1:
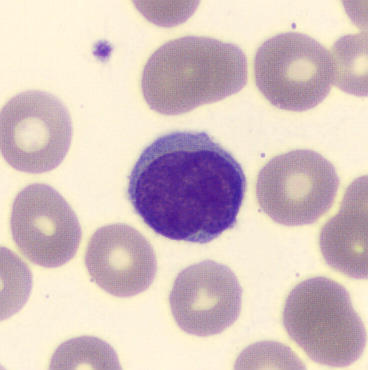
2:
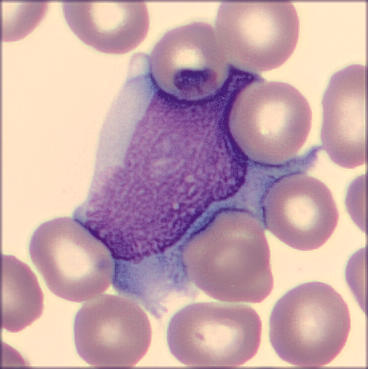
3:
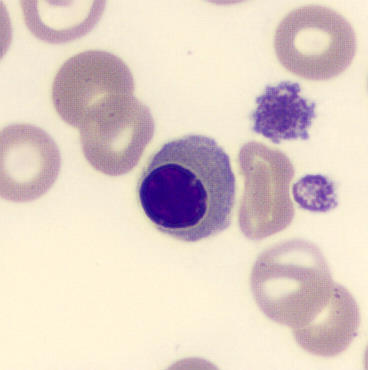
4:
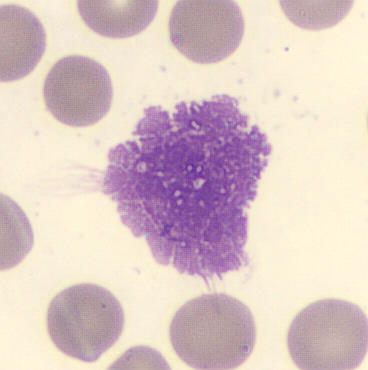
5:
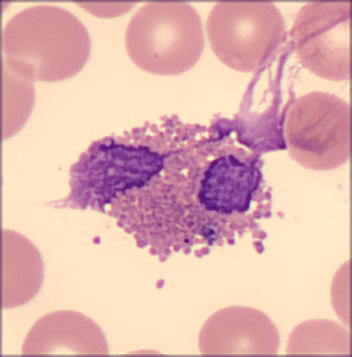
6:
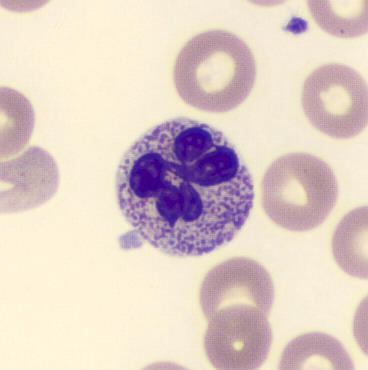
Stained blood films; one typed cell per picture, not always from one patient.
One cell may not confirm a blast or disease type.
1: Sézary cell
2: monoblast
3: erythroblast
4: lysed cell
5: eosinophil
6: neutrophil